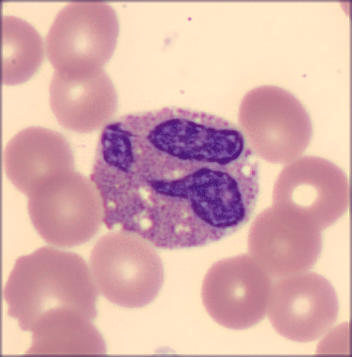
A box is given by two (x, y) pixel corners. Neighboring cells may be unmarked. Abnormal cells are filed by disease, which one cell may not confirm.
Microscope photo of a blood film.
(91, 101)-(259, 251): eosinophil